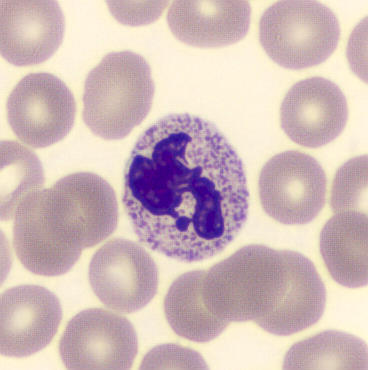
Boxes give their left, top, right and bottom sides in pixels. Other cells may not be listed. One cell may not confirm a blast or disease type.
Microscope photo of a blood film.
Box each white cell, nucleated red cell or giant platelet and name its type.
Neutrophil: left=122, top=110, right=252, bottom=263